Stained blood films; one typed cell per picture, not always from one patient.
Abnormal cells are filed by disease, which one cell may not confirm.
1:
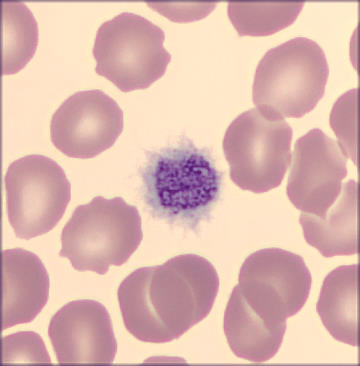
Giant platelet.
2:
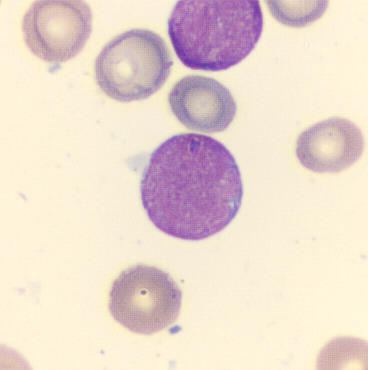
Lymphoblast.
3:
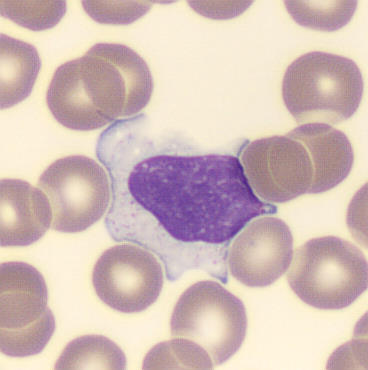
Large granular lymphocyte.
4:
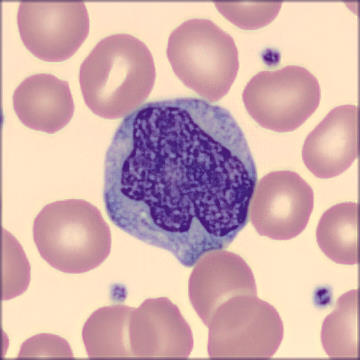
Monocyte.